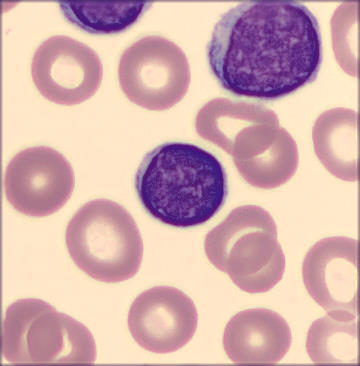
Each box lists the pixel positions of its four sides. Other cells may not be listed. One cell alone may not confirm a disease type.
Peripheral blood smear.
Chronic lymphocytic leukemia cell: left=133, top=140, right=228, bottom=229
Chronic lymphocytic leukemia cell: left=206, top=0, right=321, bottom=99